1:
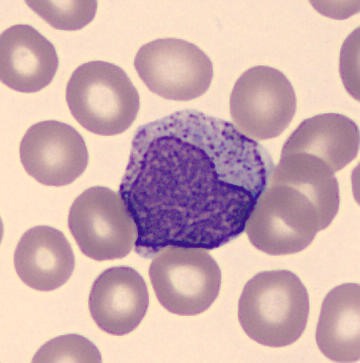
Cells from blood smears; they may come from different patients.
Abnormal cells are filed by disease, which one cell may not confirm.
Myelocyte.
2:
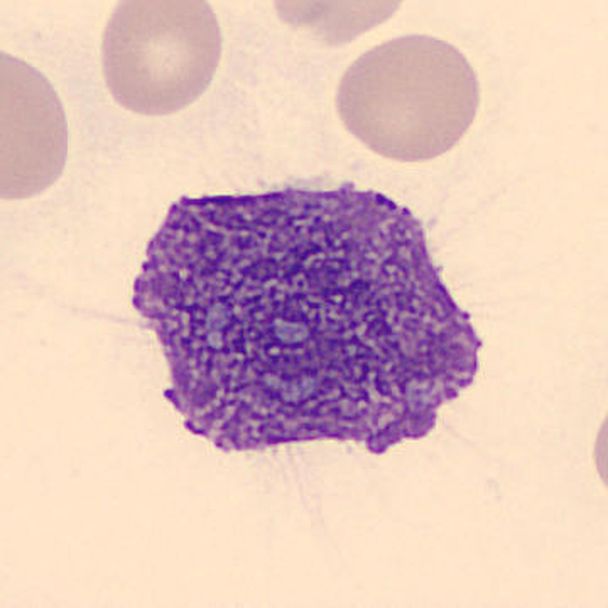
Lysed cell.
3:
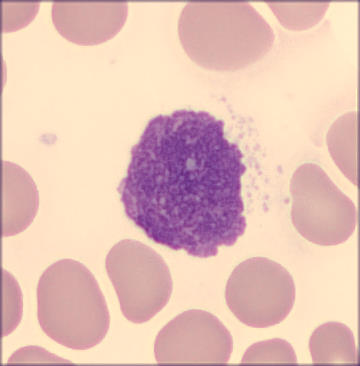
Lysed cell.